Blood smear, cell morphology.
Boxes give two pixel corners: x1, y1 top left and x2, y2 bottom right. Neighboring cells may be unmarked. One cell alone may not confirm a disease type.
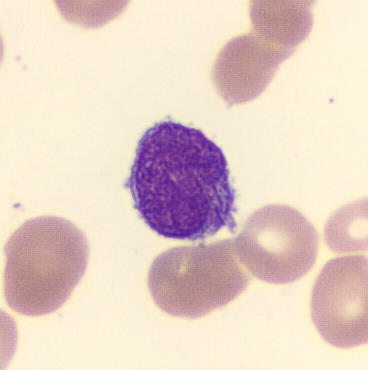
Acute promyelocytic leukemia (AML-M3) cell: x1=125 y1=117 x2=239 y2=242